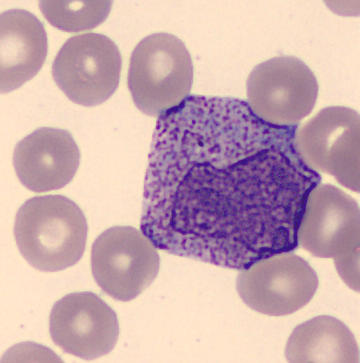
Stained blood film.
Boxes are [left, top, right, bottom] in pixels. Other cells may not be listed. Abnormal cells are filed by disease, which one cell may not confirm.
Promyelocyte: [138, 93, 318, 271]